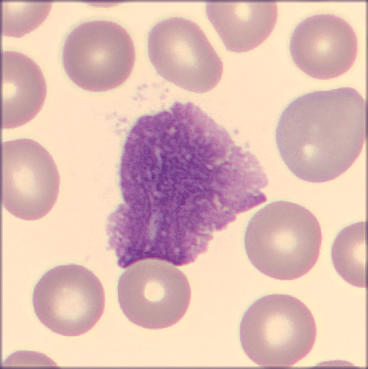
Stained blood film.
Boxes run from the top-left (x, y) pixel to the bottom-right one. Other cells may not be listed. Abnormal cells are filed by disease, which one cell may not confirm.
(105, 101) to (265, 273): lysed cell